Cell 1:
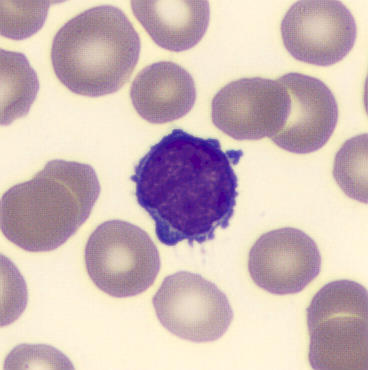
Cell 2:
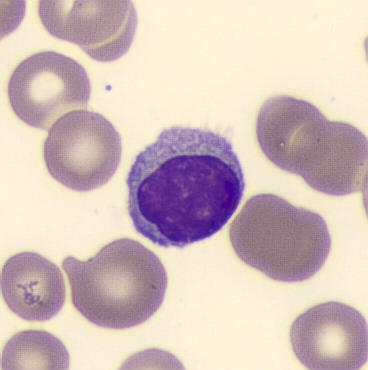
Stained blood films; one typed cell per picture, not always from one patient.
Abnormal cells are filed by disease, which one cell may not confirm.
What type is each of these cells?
Cell 1: lymphocyte
Cell 2: lymphocyte